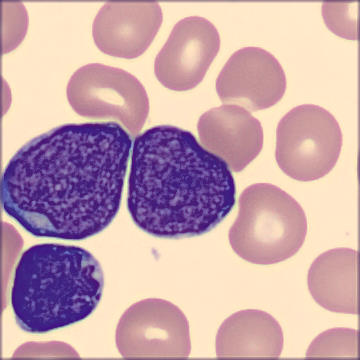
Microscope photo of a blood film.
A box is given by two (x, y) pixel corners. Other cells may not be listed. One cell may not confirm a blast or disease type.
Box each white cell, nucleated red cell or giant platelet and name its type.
3 cells are marked: undifferentiated blast (3).
Undifferentiated blast: (1, 119)-(132, 242)
Undifferentiated blast: (10, 240)-(106, 333)
Undifferentiated blast: (126, 123)-(237, 240)